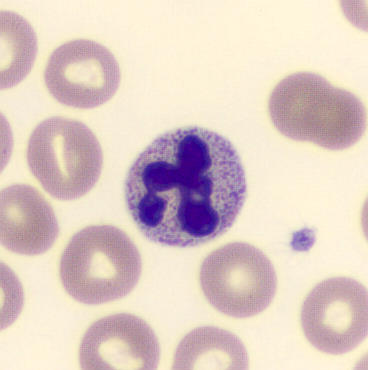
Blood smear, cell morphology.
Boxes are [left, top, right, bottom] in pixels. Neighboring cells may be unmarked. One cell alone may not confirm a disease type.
Neutrophil: [122, 123, 249, 250]